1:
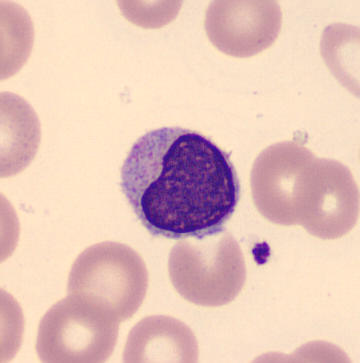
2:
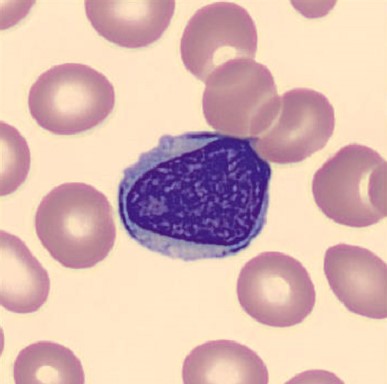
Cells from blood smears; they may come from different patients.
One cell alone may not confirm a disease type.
1: marginal zone lymphoma cell
2: mantle cell lymphoma cell